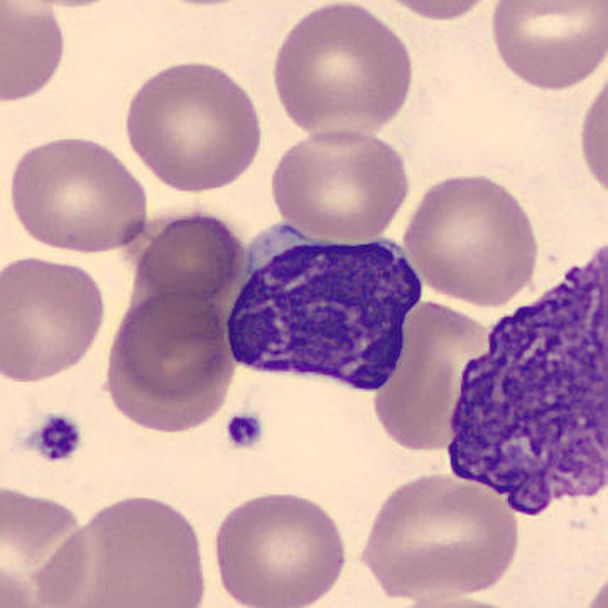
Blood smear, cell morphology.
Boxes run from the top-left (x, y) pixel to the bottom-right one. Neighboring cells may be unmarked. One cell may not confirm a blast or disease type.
Chronic lymphocytic leukemia cell: (226, 218) to (425, 393)